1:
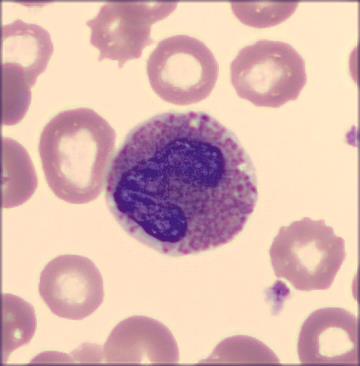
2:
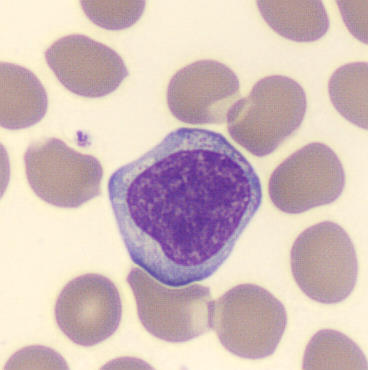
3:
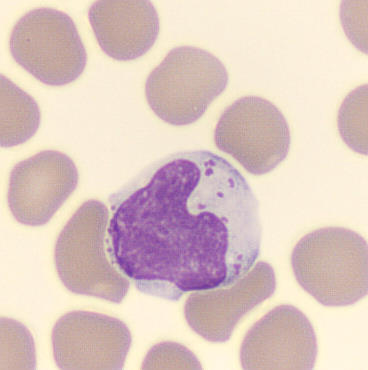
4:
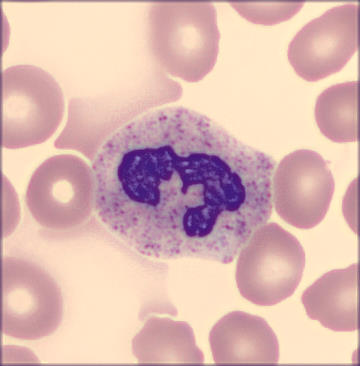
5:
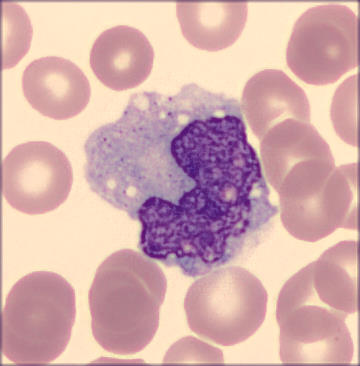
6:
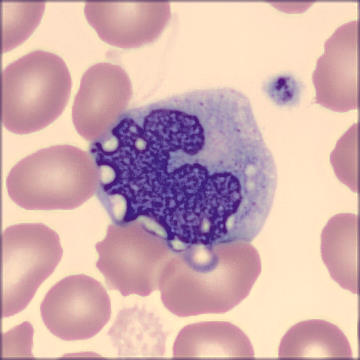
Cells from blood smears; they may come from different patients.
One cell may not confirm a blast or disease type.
1: eosinophil
2: hyperbasophilic/activated lymphocyte
3: large granular lymphocyte
4: neutrophil
5: monocyte
6: monocyte